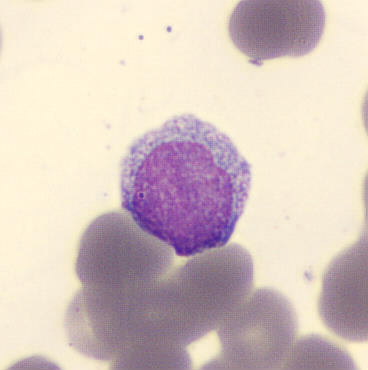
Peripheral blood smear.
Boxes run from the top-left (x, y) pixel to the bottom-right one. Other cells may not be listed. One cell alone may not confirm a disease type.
Monoblast: (116, 109) to (256, 258)